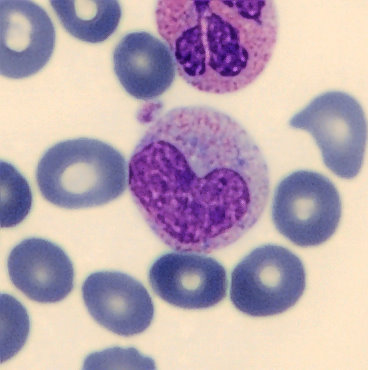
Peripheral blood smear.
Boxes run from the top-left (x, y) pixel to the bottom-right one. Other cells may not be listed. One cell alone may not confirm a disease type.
Metamyelocyte: (125, 103) to (270, 255)